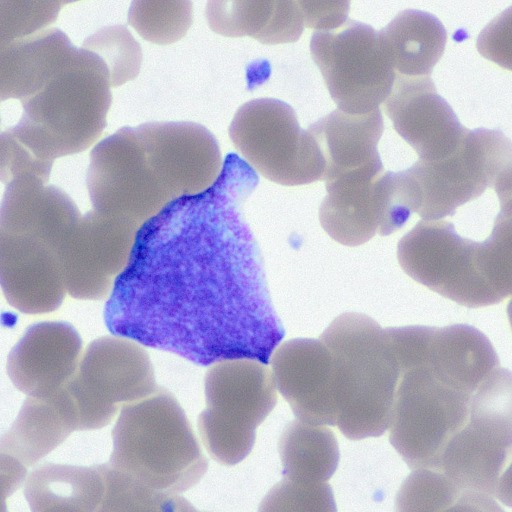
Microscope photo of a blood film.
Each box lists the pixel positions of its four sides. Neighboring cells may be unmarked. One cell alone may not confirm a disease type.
Promyelocyte: left=80, top=130, right=299, bottom=386